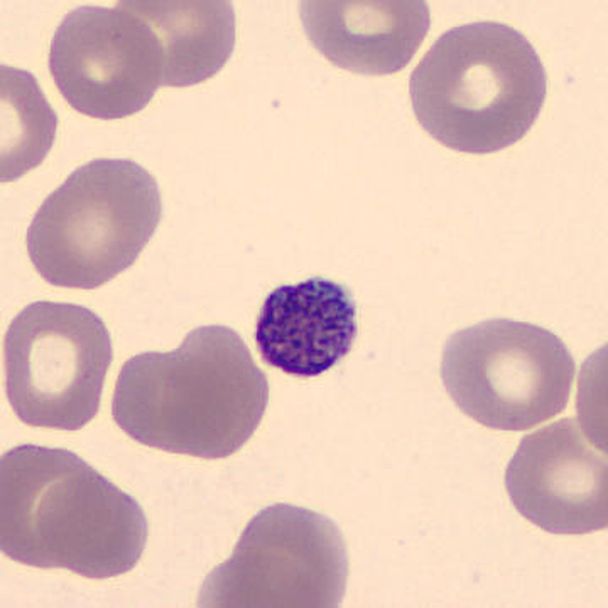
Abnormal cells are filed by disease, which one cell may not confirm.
Microscope photo of a blood film.
Giant platelet.